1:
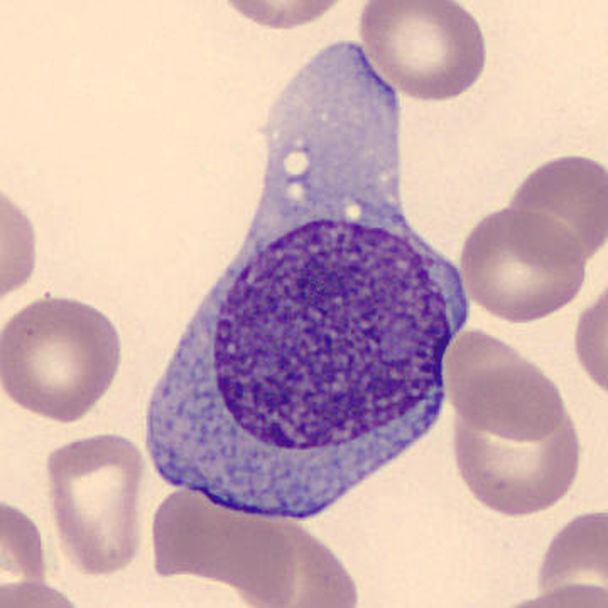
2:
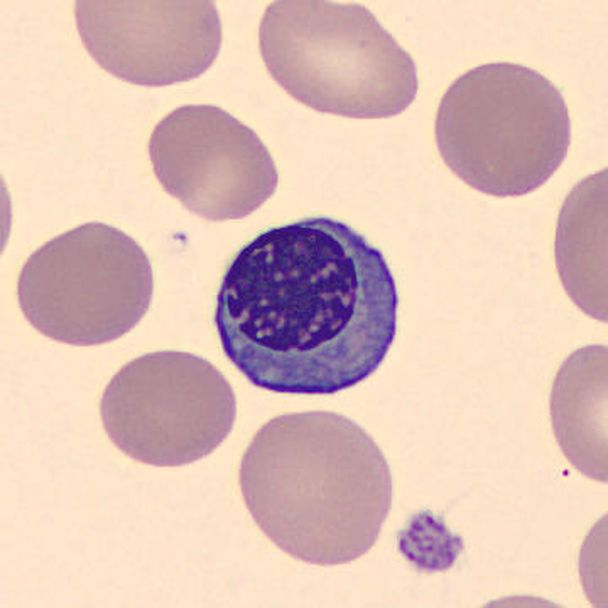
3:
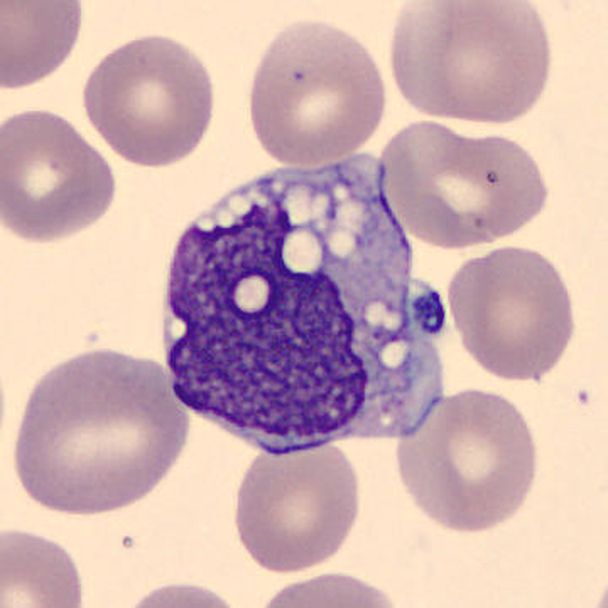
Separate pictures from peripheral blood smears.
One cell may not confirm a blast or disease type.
1: myeloblast
2: erythroblast
3: monocyte